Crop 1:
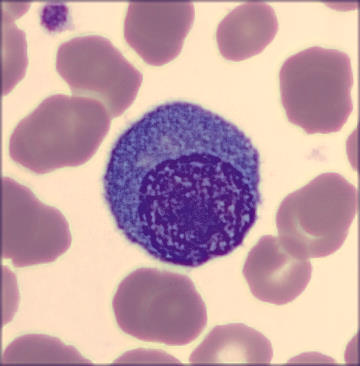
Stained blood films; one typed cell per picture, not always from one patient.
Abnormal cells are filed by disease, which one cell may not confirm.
Hyperbasophilic/activated lymphocyte.
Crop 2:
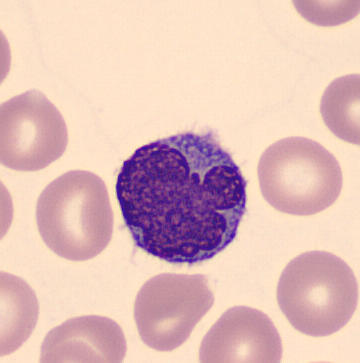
Marginal zone lymphoma cell.